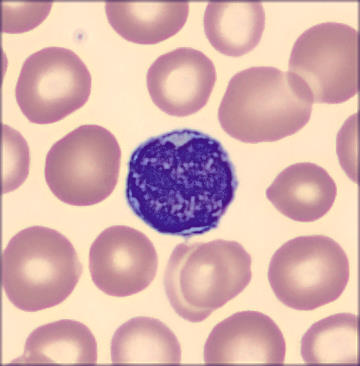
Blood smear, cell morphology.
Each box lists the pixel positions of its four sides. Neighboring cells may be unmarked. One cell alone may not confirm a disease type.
left=123, top=125, right=238, bottom=237: follicular lymphoma cell